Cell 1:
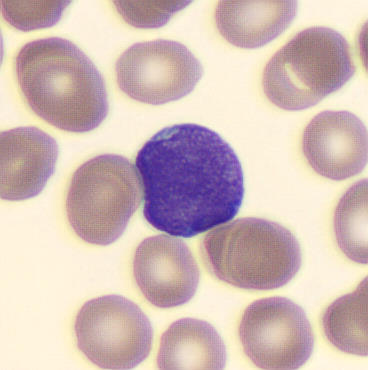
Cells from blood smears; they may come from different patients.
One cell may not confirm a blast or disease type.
Undifferentiated blast.
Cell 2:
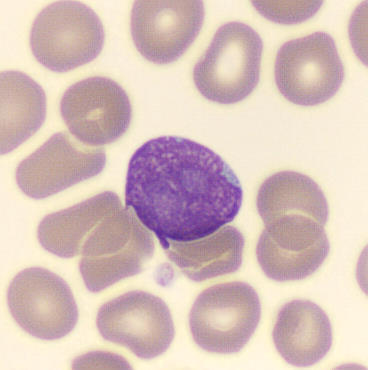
Undifferentiated blast.
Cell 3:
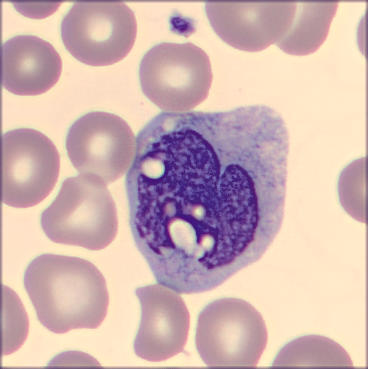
Monocyte.
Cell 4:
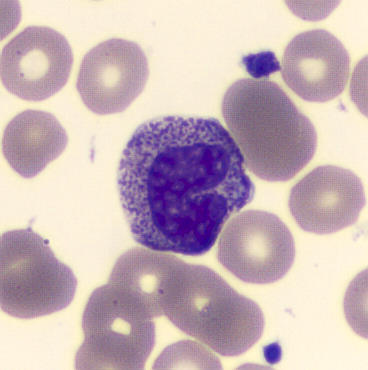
Metamyelocyte.
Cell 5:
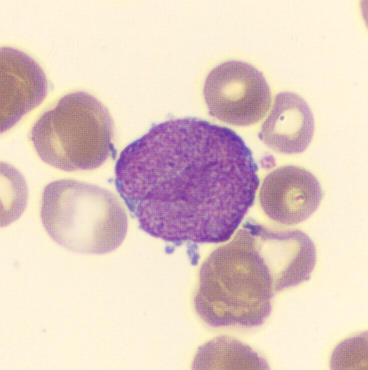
Acute promyelocytic leukemia (AML-M3) cell.
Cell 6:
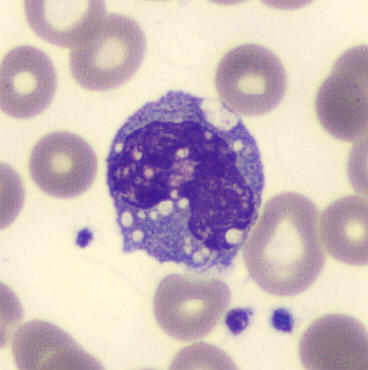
Monocyte.